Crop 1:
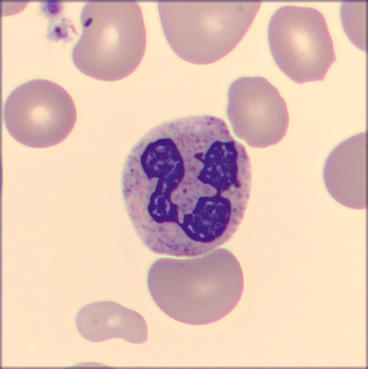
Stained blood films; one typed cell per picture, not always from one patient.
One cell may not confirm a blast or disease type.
Neutrophil.
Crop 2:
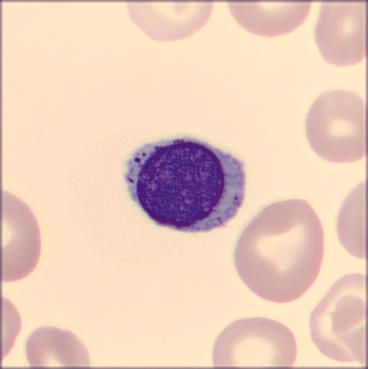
Large granular lymphocyte.